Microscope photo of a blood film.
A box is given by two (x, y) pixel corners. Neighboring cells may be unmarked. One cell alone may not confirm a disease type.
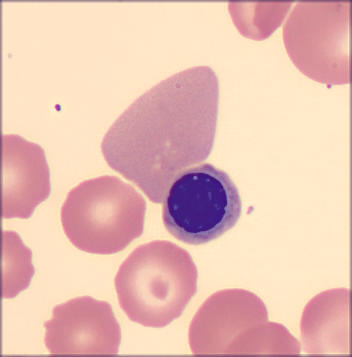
(162, 163)-(242, 246): erythroblast